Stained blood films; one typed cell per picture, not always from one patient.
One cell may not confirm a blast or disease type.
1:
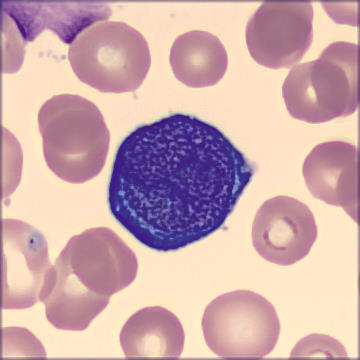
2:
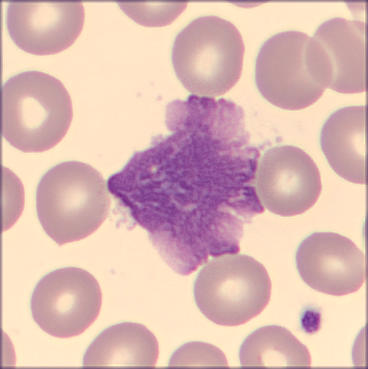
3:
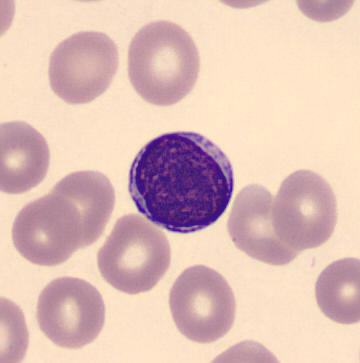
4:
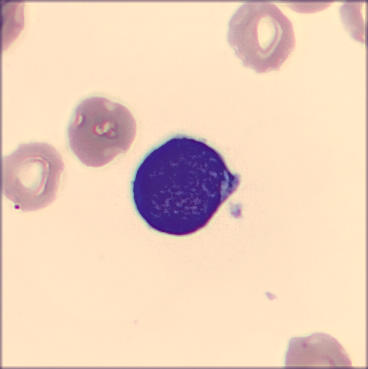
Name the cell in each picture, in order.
1: lymphoblast
2: lysed cell
3: chronic lymphocytic leukemia cell
4: lymphoblast